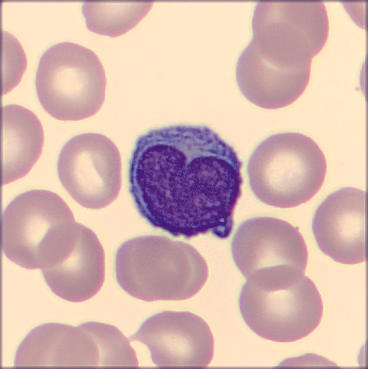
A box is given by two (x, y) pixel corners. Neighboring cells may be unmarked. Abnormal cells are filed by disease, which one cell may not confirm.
Stained blood film.
Lymphocyte: (127, 121)-(243, 239)